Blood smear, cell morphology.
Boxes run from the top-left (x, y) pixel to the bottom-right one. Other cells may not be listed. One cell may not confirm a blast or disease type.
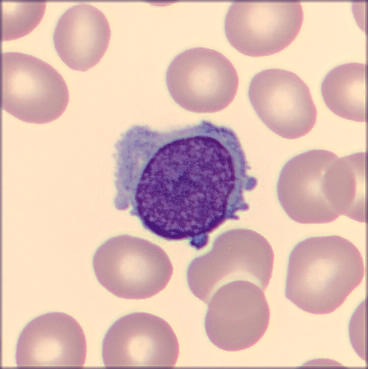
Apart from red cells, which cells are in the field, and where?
Lymphocyte: (113, 119) to (249, 246)